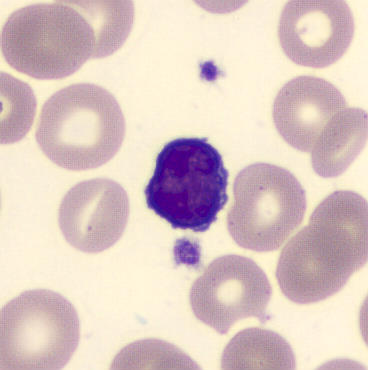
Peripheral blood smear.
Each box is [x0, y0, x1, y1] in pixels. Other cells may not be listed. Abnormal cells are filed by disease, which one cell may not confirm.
Lymphocyte: [144, 133, 230, 232]